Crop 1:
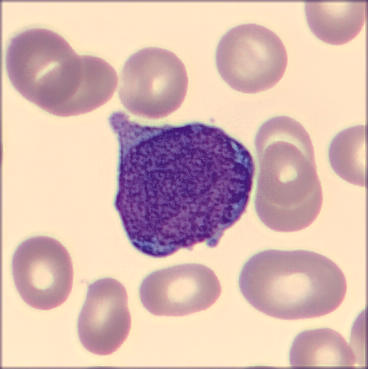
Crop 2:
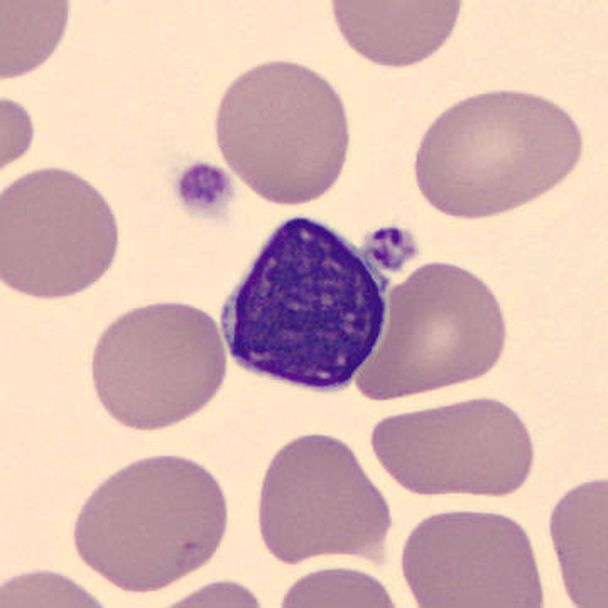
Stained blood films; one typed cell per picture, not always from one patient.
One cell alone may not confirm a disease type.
Crop 1: acute promyelocytic leukemia (AML-M3) cell
Crop 2: chronic lymphocytic leukemia cell